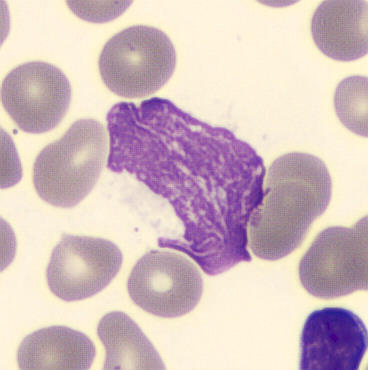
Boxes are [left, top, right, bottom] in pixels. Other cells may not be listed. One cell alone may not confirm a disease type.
Microscope photo of a blood film.
[104, 96, 266, 277]: lysed cell